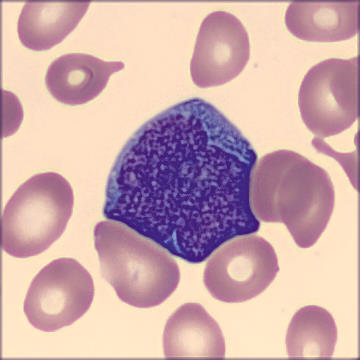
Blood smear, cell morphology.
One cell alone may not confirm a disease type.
Undifferentiated blast.